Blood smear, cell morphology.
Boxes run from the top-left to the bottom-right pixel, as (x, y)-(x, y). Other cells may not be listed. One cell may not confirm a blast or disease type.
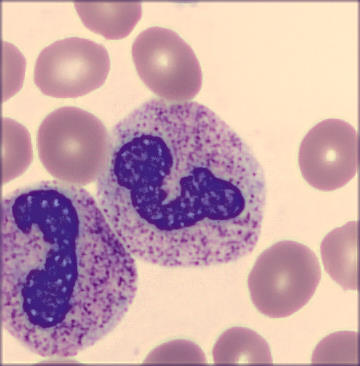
(0, 179)-(140, 360): neutrophil
(91, 98)-(269, 270): neutrophil